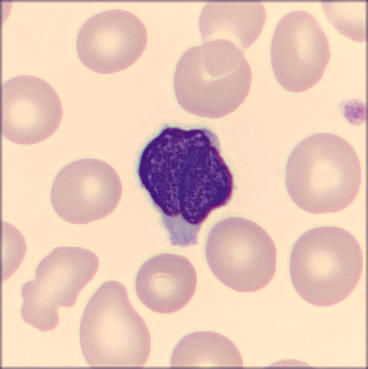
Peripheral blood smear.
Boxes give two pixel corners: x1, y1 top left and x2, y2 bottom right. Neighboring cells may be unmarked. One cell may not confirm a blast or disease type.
Sézary cell: x1=135 y1=124 x2=233 y2=247